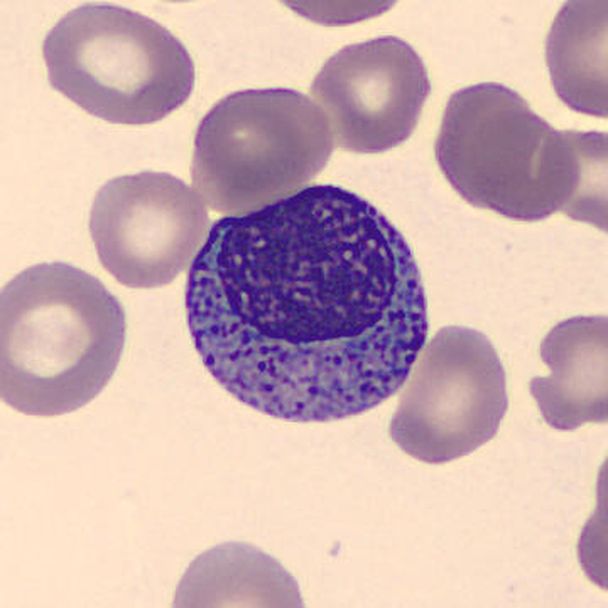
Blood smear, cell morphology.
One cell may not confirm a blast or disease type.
Classified as a myelocyte.